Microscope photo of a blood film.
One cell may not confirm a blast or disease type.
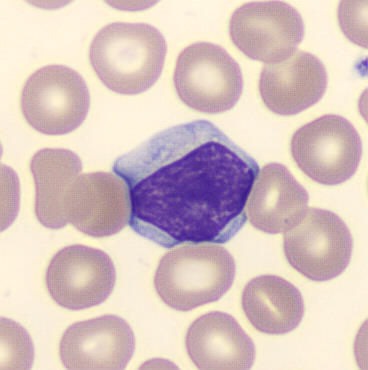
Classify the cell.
This is a hyperbasophilic/activated lymphocyte.